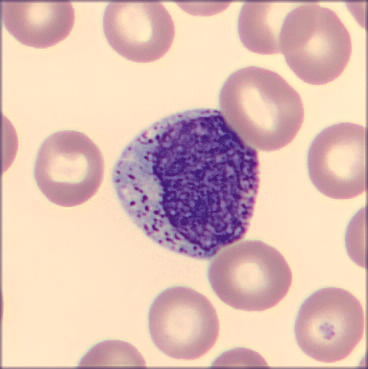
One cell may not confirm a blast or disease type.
Microscope photo of a blood film.
This is a myelocyte.